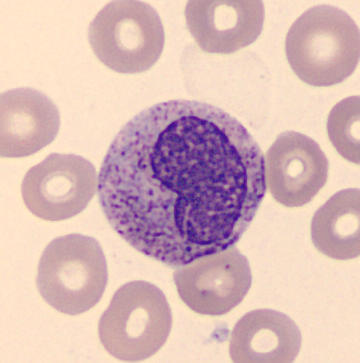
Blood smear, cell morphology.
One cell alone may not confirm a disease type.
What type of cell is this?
The cell is a metamyelocyte.